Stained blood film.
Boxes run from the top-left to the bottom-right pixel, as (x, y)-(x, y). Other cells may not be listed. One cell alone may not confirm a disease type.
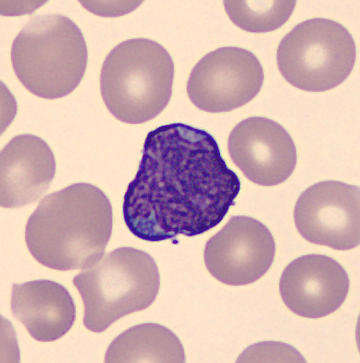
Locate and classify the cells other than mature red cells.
Lymphoblast: (121, 122)-(240, 243)